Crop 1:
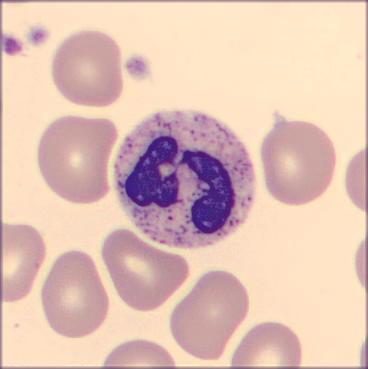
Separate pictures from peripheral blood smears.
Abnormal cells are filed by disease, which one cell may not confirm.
Neutrophil.
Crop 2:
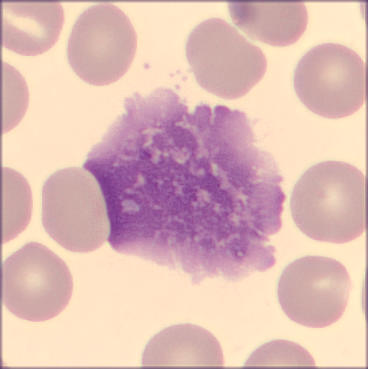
Lysed cell.
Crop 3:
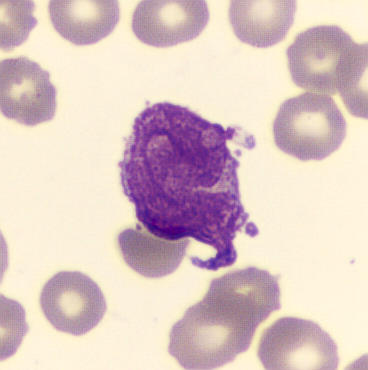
Acute promyelocytic leukemia (AML-M3) cell.
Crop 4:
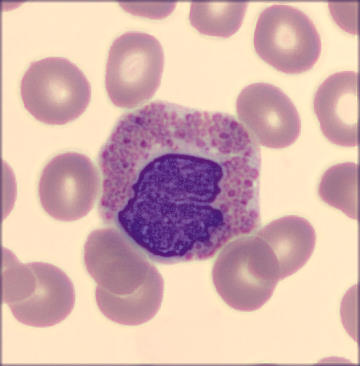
Eosinophil.